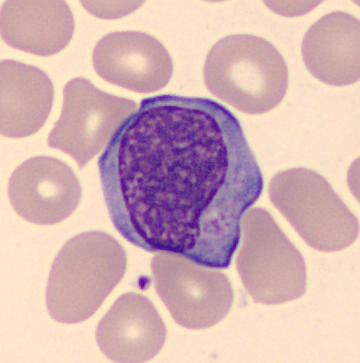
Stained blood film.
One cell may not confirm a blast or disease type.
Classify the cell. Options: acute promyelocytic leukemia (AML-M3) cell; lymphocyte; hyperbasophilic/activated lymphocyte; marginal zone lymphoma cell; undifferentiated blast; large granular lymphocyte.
This is a hyperbasophilic/activated lymphocyte.